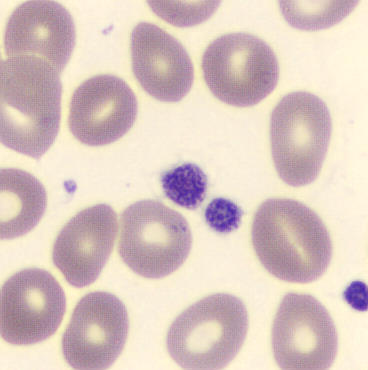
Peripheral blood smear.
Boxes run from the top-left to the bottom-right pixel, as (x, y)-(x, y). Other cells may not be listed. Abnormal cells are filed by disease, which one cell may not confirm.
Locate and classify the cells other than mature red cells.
Giant platelet: (149, 149)-(202, 204)